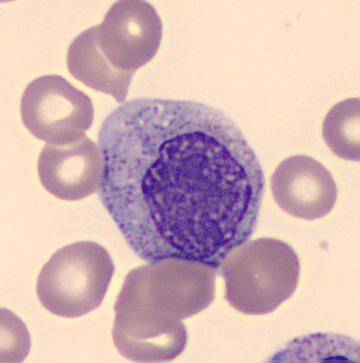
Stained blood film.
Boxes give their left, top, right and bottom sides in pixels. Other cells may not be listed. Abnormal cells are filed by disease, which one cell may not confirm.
Myelocyte: left=93, top=96, right=265, bottom=273